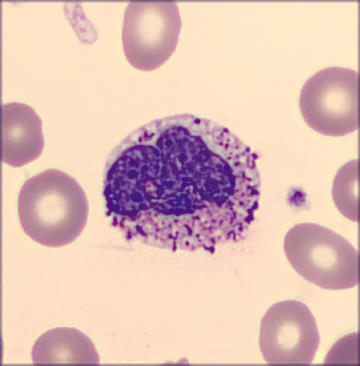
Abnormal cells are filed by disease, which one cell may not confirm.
Microscope photo of a blood film.
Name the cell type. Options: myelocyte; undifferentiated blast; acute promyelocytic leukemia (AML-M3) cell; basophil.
The cell is a basophil.